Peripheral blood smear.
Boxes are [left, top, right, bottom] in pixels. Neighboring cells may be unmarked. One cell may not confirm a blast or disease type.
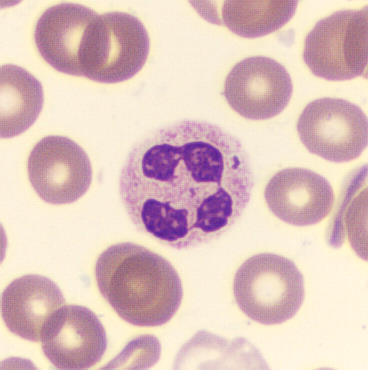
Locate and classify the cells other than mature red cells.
Neutrophil: [118, 116, 255, 252]